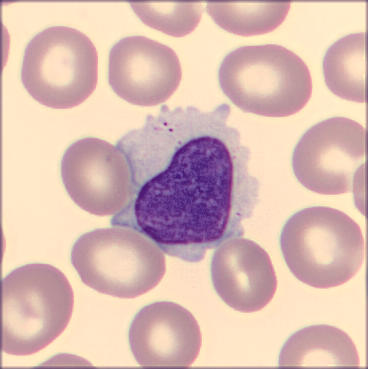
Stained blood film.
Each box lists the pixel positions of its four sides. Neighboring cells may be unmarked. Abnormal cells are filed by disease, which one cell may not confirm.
Large granular lymphocyte: left=111, top=102, right=256, bottom=263